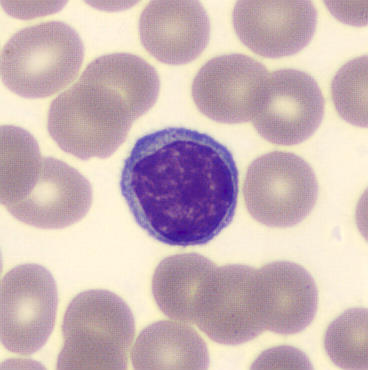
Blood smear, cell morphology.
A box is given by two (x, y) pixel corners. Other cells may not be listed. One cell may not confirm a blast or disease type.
(118, 122)-(241, 250): lymphocyte